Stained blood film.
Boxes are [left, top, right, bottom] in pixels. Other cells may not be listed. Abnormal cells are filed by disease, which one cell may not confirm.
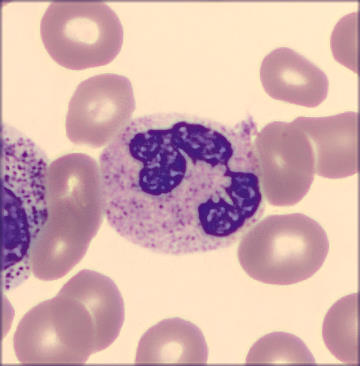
[98, 107, 263, 256]: neutrophil